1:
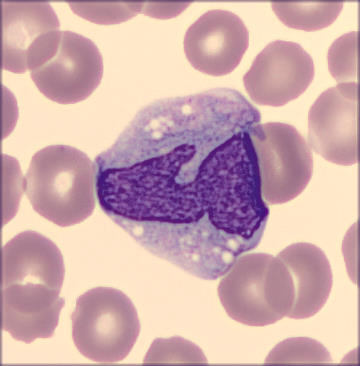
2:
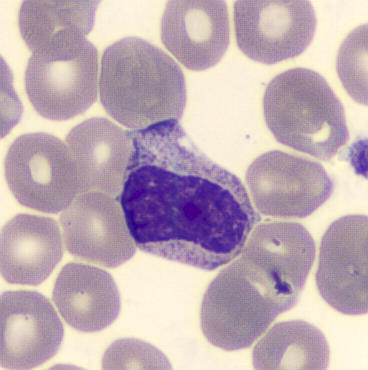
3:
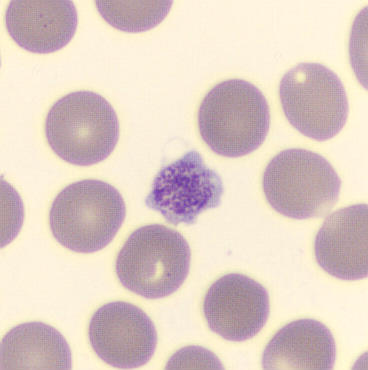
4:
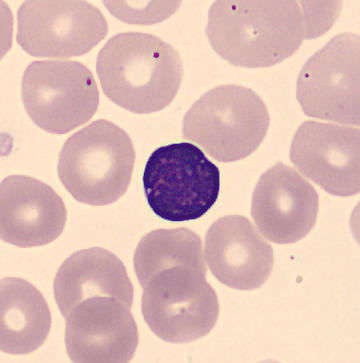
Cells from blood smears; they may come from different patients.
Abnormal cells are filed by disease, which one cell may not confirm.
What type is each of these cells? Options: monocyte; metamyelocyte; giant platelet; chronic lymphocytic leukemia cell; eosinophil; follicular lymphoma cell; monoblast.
1: monocyte
2: metamyelocyte
3: giant platelet
4: follicular lymphoma cell